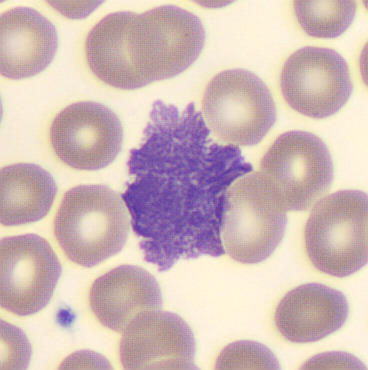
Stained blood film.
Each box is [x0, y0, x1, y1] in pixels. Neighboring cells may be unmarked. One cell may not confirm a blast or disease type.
Lysed cell: [119, 102, 254, 272]